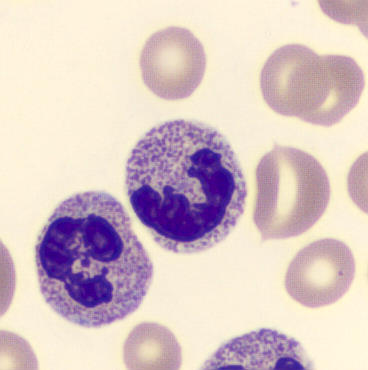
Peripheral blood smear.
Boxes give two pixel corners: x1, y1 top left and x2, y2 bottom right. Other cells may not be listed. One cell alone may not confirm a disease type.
Neutrophil: x1=35 y1=188 x2=153 y2=332
Neutrophil: x1=123 y1=116 x2=250 y2=256